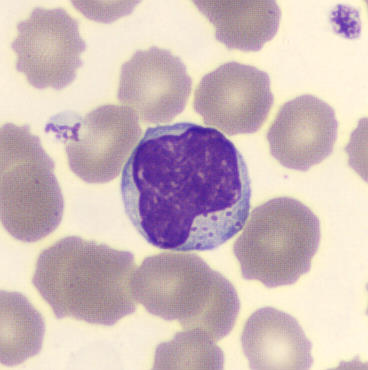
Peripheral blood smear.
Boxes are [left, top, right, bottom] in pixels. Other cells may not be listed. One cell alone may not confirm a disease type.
Large granular lymphocyte: [121, 120, 255, 254]